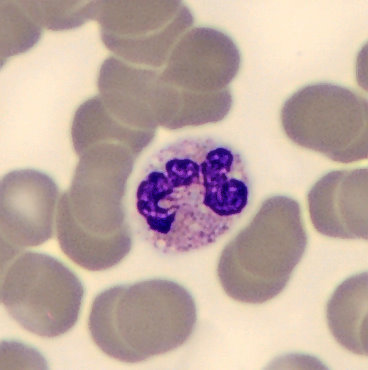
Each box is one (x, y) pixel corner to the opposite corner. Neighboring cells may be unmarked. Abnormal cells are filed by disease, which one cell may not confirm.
Microscope photo of a blood film.
Neutrophil: (132, 133) to (254, 259)